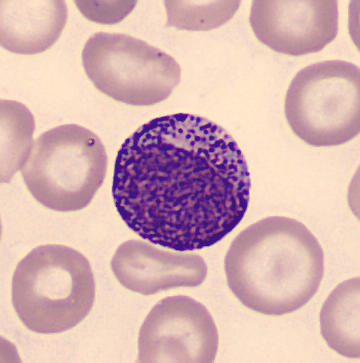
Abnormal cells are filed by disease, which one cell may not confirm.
Stained blood film.
The cell is a myelocyte.